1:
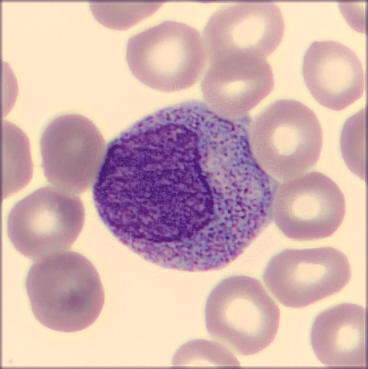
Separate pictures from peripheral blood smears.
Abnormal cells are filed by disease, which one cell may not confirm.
Promyelocyte.
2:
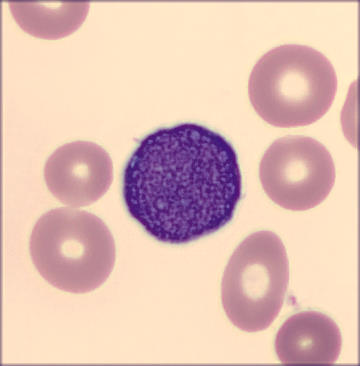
Lymphoblast.